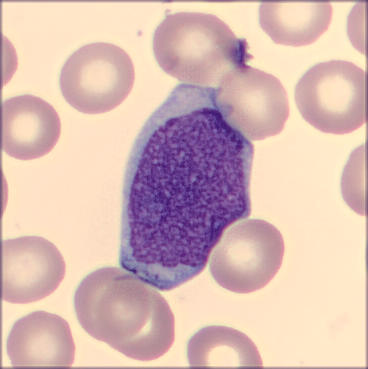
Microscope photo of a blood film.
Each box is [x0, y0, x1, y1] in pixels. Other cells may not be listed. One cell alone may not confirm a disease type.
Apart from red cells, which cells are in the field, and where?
Myeloblast: [117, 82, 255, 291]